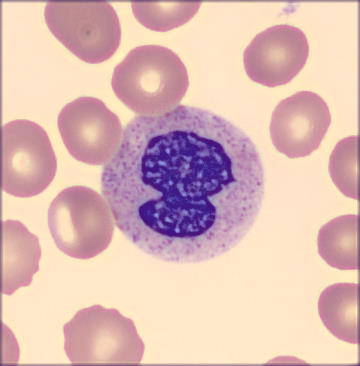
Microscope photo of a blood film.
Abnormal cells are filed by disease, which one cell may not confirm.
This is a neutrophil.